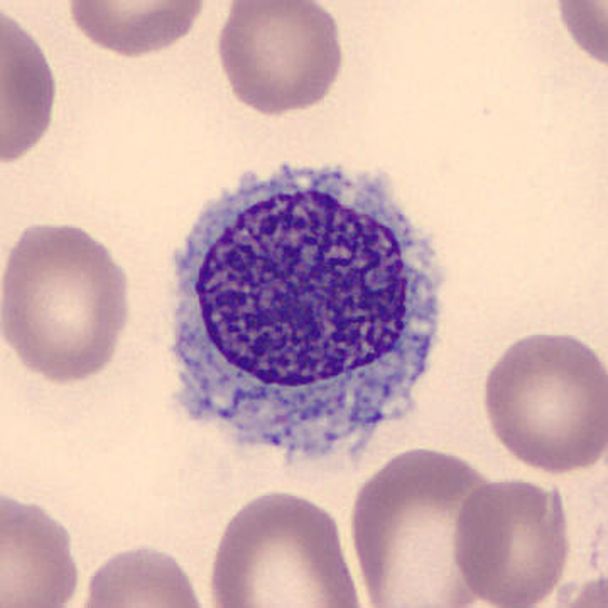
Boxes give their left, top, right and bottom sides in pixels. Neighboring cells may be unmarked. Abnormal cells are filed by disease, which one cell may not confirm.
Blood smear, cell morphology.
Monocyte: left=163, top=159, right=444, bottom=479